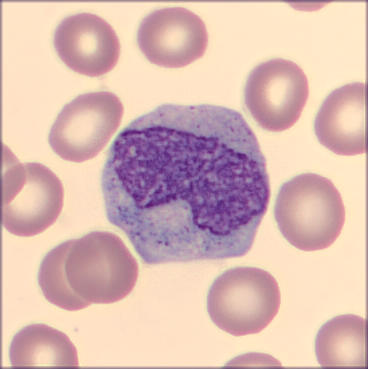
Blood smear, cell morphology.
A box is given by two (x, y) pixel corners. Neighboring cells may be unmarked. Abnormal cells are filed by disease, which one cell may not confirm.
Monocyte: (99, 100)-(272, 264)